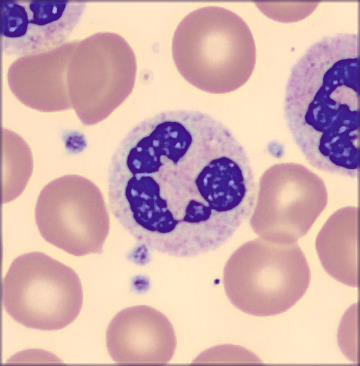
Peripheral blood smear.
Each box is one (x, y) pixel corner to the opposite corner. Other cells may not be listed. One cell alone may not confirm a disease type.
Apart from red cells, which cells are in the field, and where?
Neutrophil: (106, 106) to (252, 258)
Neutrophil: (281, 32) to (359, 178)